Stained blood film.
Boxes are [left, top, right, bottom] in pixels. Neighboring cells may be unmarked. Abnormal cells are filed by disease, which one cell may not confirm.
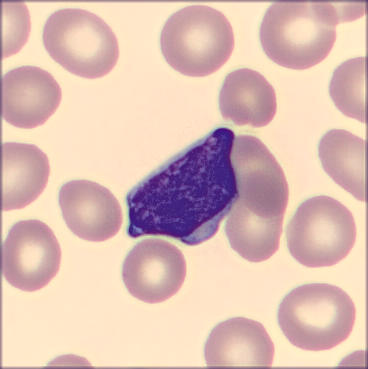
Chronic lymphocytic leukemia cell: [123, 123, 240, 247]